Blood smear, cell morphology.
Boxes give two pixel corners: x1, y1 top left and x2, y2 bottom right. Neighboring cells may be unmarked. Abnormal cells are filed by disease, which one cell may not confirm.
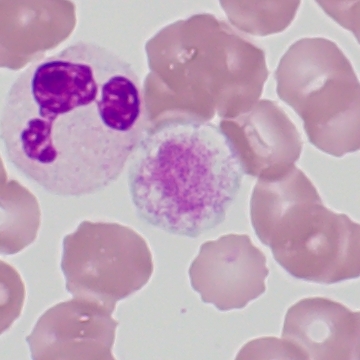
x1=0 y1=40 x2=155 y2=187: neutrophil
x1=127 y1=117 x2=242 y2=239: giant platelet